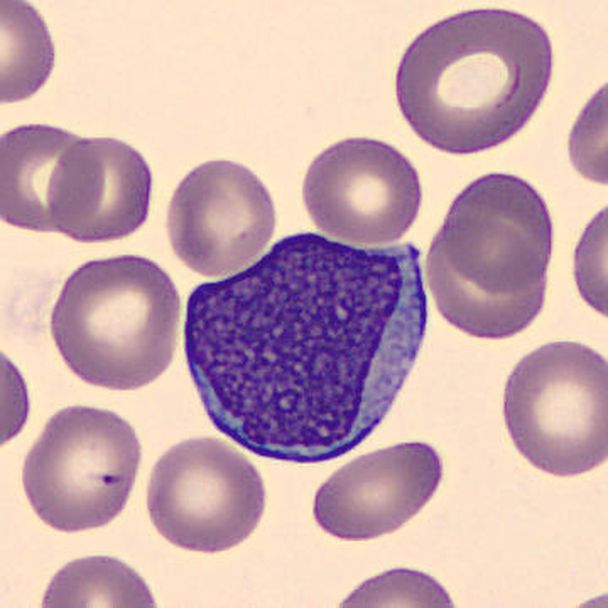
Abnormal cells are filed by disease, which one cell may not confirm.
Blood smear, cell morphology.
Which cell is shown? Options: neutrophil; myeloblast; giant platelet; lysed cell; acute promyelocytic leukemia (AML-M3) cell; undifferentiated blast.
The cell is a myeloblast.